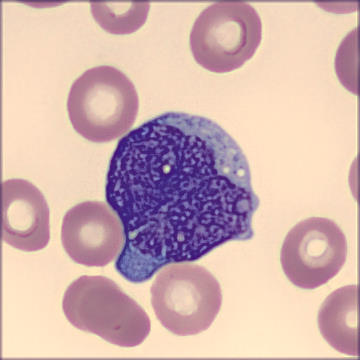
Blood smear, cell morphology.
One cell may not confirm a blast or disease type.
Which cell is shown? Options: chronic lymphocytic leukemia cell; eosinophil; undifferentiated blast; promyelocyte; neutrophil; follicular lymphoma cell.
This is an undifferentiated blast.